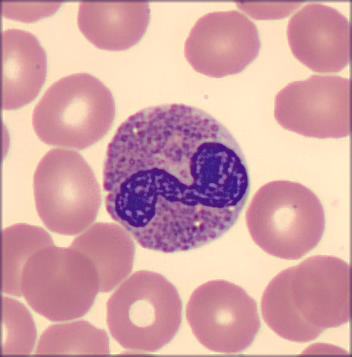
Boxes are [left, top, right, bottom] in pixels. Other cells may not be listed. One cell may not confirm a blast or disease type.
Microscope photo of a blood film.
Eosinophil: [102, 100, 251, 252]